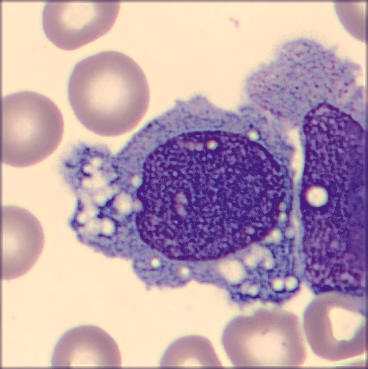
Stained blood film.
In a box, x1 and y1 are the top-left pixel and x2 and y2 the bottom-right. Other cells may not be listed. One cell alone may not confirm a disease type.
Monoblast: x1=83 y1=87 x2=353 y2=297
Lysed cell: x1=294 y1=41 x2=368 y2=309